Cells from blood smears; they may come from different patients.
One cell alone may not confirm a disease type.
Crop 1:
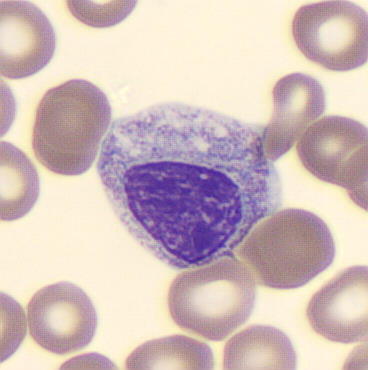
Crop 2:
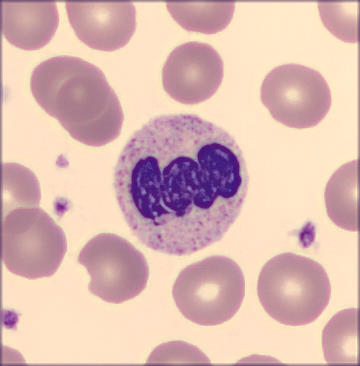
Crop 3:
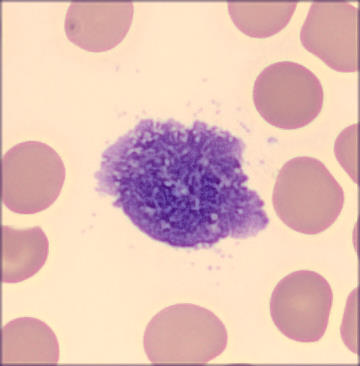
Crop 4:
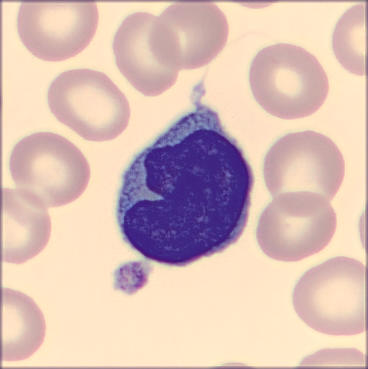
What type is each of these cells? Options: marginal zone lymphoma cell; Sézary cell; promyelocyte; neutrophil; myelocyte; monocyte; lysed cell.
Crop 1: myelocyte
Crop 2: neutrophil
Crop 3: lysed cell
Crop 4: Sézary cell